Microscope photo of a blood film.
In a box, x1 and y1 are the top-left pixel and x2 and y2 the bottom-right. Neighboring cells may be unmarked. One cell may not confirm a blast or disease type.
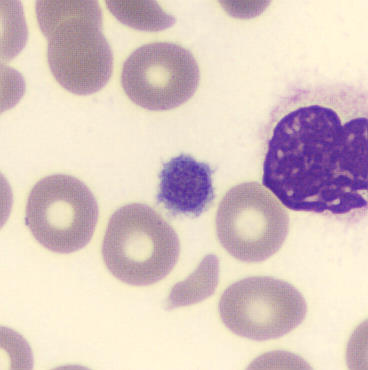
Giant platelet: x1=125 y1=152 x2=235 y2=298